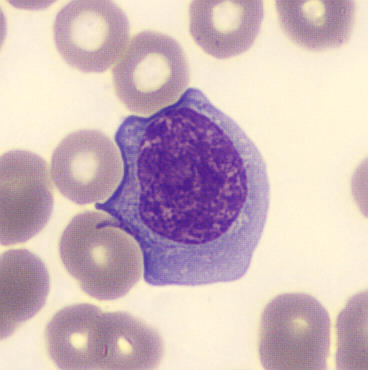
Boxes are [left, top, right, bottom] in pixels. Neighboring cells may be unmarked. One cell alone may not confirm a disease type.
Microscope photo of a blood film.
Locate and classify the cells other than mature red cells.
Hyperbasophilic/activated lymphocyte: [99, 86, 271, 290]